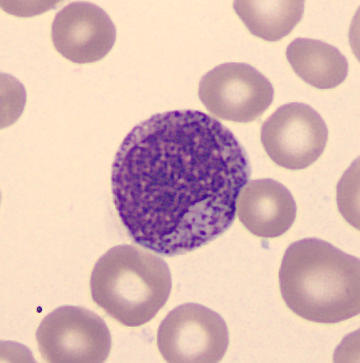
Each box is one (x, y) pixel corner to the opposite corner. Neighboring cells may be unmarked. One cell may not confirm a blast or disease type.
Blood smear, cell morphology.
Myelocyte: (107, 105) to (250, 255)